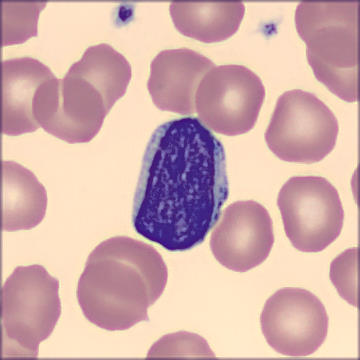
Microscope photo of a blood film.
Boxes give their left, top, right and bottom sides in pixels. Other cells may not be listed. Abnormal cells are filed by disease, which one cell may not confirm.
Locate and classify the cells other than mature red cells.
Chronic lymphocytic leukemia cell: left=130, top=116, right=230, bottom=252